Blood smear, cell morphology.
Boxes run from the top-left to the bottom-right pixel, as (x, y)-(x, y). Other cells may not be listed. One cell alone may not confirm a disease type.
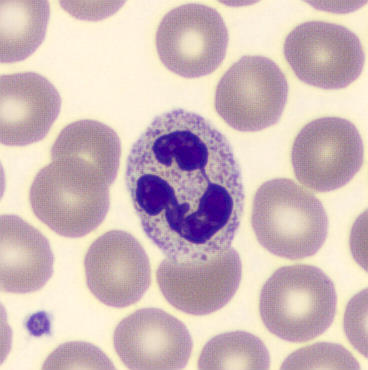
Neutrophil: (124, 105)-(246, 259)